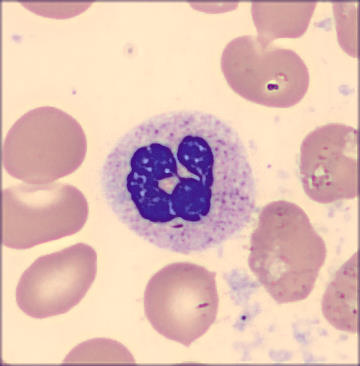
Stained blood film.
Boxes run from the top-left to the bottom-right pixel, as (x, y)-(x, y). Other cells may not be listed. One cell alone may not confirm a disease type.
(100, 105)-(255, 256): neutrophil